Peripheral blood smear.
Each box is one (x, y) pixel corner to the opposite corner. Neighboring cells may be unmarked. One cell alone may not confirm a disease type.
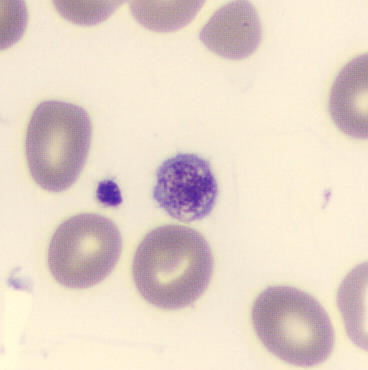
(134, 142) to (238, 229): giant platelet